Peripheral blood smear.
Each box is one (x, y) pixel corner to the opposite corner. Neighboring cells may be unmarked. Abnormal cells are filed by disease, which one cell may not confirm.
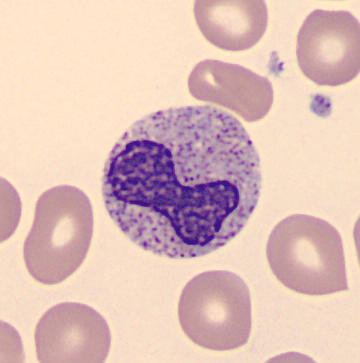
(99, 103) to (263, 261): metamyelocyte